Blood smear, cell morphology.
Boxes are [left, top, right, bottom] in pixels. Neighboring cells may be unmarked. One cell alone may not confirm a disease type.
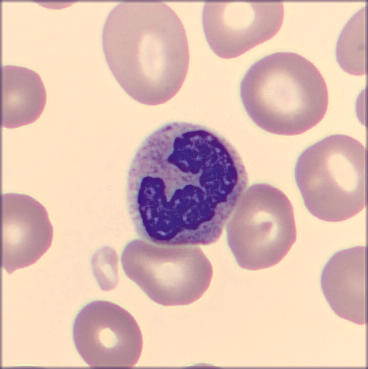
Neutrophil: [125, 118, 246, 246]